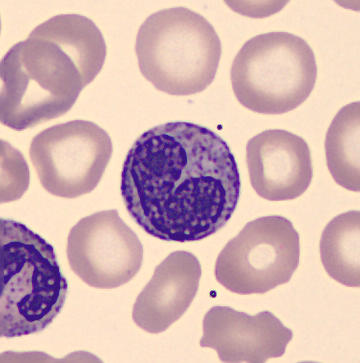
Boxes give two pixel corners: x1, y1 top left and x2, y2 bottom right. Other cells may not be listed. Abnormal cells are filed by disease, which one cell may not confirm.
Microscope photo of a blood film.
Metamyelocyte: x1=118 y1=118 x2=243 y2=243